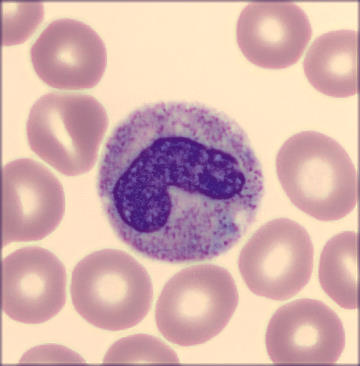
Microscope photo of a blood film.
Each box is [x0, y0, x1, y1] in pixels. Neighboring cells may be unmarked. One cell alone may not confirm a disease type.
Neutrophil: [96, 98, 265, 264]